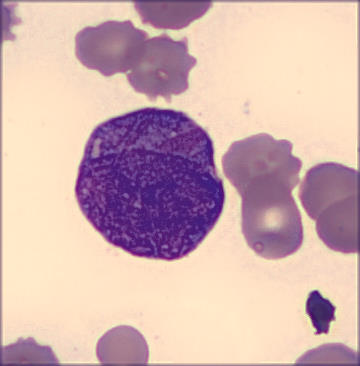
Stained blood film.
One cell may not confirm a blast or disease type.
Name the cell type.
Acute promyelocytic leukemia (AML-M3) cell.